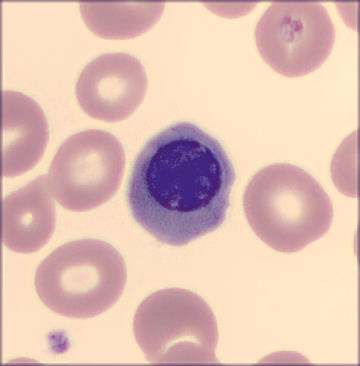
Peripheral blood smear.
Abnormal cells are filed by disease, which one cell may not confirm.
Cell type: erythroblast.